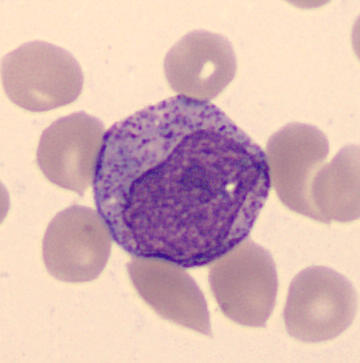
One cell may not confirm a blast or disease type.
Peripheral blood smear.
The cell is a promyelocyte.